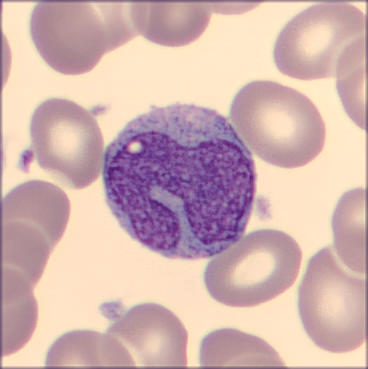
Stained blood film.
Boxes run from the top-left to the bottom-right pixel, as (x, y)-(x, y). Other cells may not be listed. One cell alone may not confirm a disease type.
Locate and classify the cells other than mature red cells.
Monocyte: (100, 101)-(257, 262)